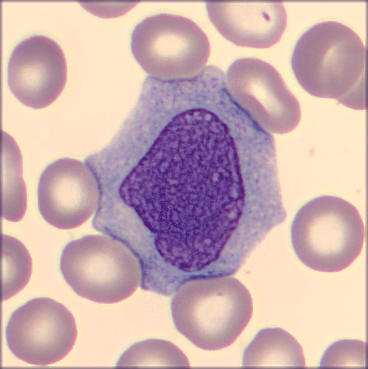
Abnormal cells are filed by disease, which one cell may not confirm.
Microscope photo of a blood film.
Cell type: monoblast.